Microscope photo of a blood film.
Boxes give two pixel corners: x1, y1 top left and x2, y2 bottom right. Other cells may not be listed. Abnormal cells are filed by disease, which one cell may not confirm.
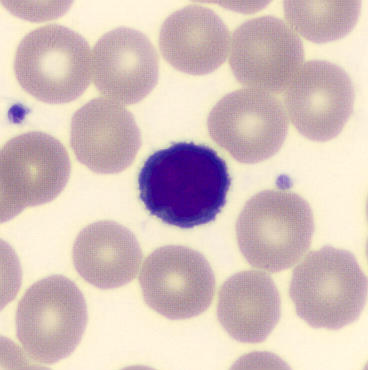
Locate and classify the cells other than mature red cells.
Lymphocyte: x1=135 y1=136 x2=232 y2=231